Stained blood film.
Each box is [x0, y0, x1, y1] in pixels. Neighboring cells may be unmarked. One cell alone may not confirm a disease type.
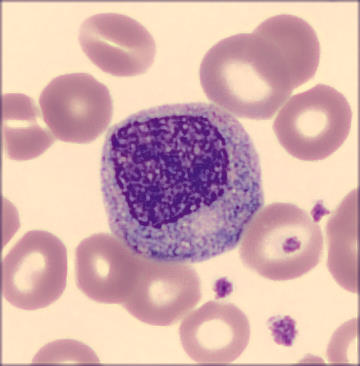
Promyelocyte: [99, 99, 264, 264]